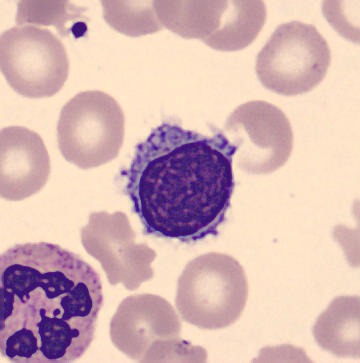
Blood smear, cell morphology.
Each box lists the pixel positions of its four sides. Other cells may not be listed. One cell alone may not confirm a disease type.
Neutrophil: left=0, top=232, right=92, bottom=362